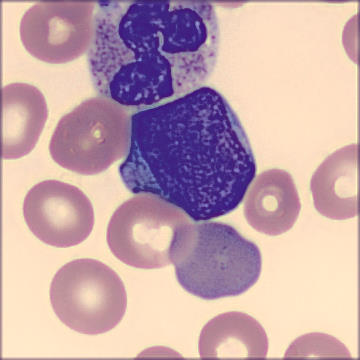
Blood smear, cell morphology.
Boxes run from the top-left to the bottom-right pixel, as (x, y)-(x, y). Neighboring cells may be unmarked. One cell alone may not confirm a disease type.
Myeloblast: (119, 86)-(257, 220)